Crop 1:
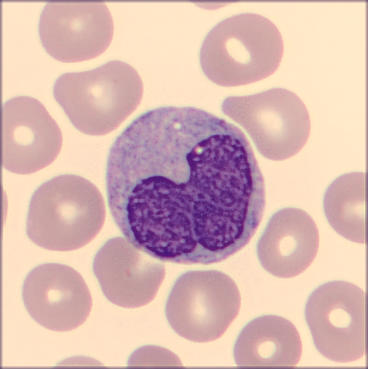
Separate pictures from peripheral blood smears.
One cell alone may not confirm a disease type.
Monocyte.
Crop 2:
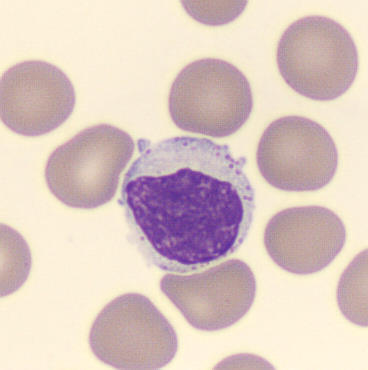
Large granular lymphocyte.
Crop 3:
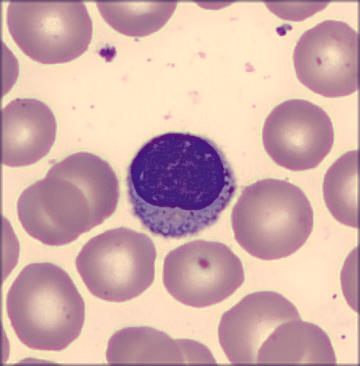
Large granular lymphocyte.
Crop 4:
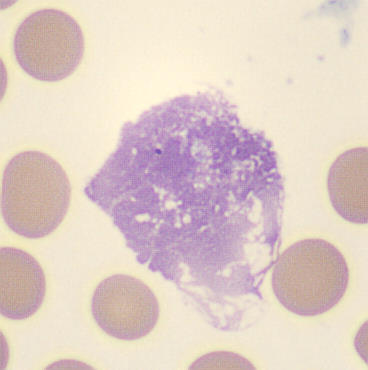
Lysed cell.
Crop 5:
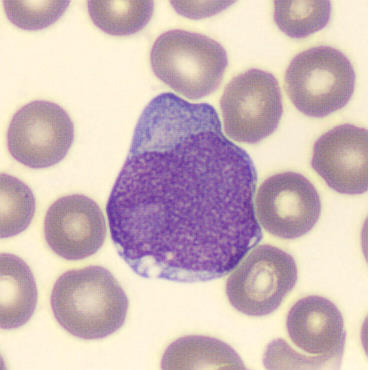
Undifferentiated blast.
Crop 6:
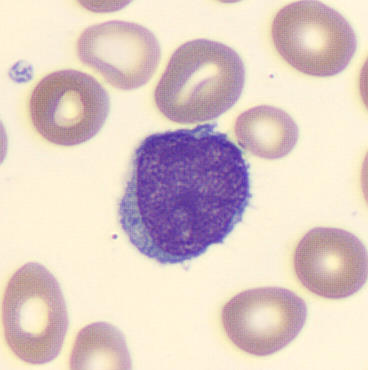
Mantle cell lymphoma cell.